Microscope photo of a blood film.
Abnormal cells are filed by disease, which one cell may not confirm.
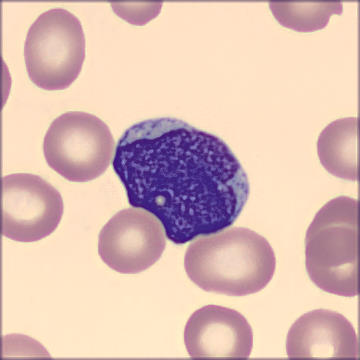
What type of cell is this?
The cell is an undifferentiated blast.